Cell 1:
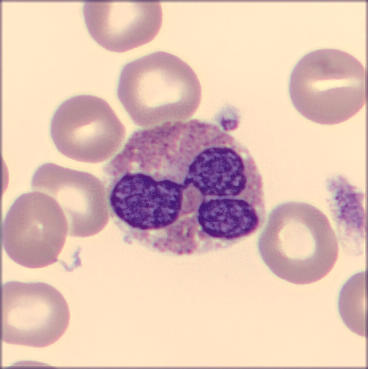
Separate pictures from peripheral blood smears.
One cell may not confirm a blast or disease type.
Eosinophil.
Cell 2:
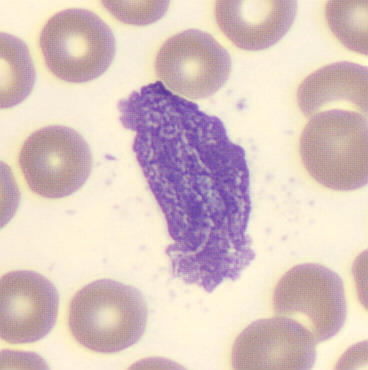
Lysed cell.